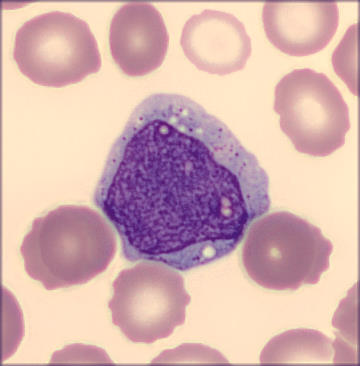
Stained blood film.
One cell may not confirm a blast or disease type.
Cell type: monocyte.